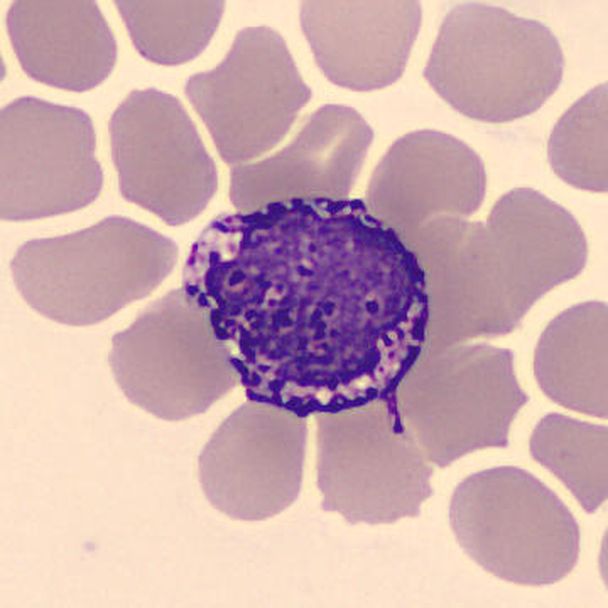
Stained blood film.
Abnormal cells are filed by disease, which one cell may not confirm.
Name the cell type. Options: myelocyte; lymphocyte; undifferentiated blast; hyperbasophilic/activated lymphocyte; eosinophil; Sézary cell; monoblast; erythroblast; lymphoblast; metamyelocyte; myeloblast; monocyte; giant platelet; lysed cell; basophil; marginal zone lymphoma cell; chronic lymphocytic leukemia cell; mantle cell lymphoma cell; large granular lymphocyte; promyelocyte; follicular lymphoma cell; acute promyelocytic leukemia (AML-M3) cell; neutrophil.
This is a basophil.